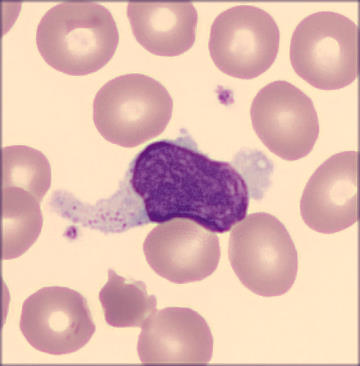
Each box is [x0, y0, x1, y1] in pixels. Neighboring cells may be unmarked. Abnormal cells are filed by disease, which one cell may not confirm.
Blood smear, cell morphology.
Large granular lymphocyte: [124, 131, 249, 236]